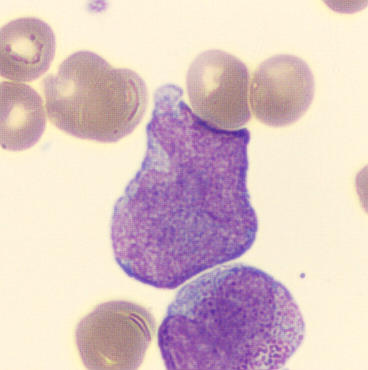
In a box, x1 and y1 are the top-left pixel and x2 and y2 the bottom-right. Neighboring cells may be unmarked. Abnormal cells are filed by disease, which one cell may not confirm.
Blood smear, cell morphology.
Acute promyelocytic leukemia (AML-M3) cell: x1=107 y1=83 x2=261 y2=293
Acute promyelocytic leukemia (AML-M3) cell: x1=147 y1=274 x2=297 y2=370